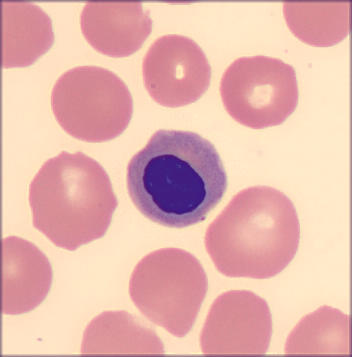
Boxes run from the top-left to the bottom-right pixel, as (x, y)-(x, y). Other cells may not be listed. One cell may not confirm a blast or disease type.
Stained blood film.
Erythroblast: (126, 128)-(227, 229)